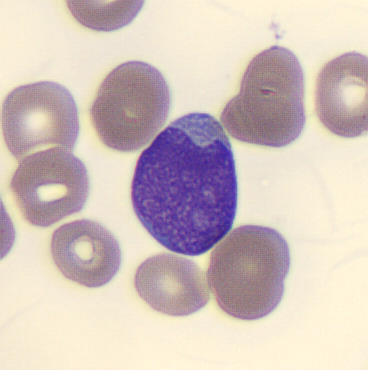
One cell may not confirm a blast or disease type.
Blood smear, cell morphology.
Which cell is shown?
The cell is a myeloblast.